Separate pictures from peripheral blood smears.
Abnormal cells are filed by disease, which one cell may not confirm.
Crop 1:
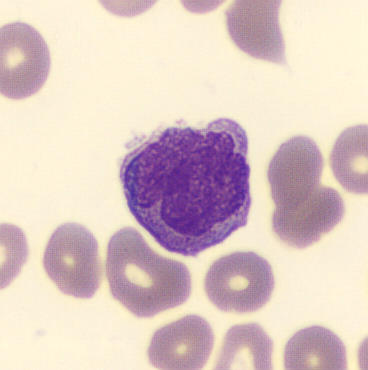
Acute promyelocytic leukemia (AML-M3) cell.
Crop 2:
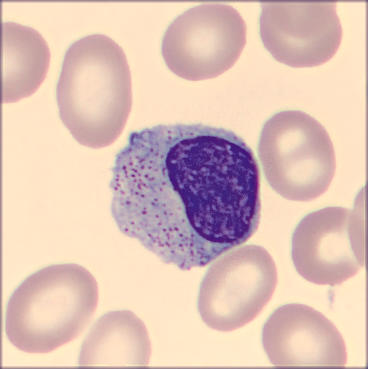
Large granular lymphocyte.